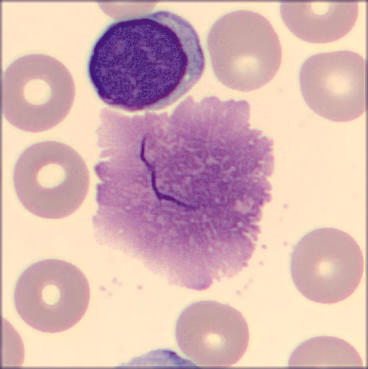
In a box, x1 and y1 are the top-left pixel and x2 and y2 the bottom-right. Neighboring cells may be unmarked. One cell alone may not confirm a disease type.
Peripheral blood smear.
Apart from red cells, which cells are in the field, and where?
Marginal zone lymphoma cell: x1=76 y1=17 x2=199 y2=94
Lysed cell: x1=92 y1=98 x2=273 y2=290